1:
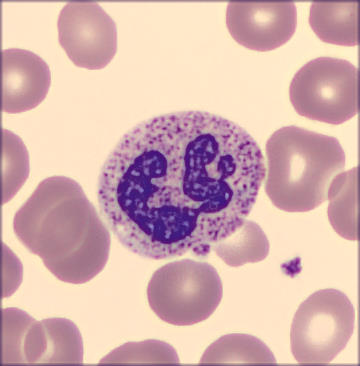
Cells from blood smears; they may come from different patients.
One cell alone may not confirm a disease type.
Neutrophil.
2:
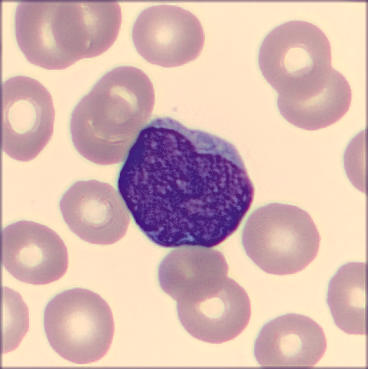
Lymphoblast.
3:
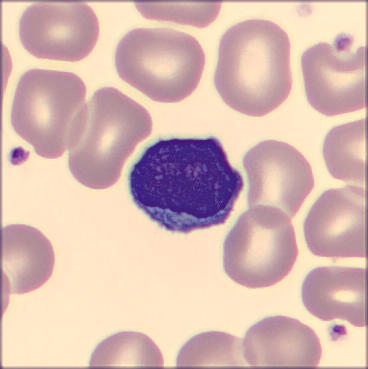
Lymphocyte.